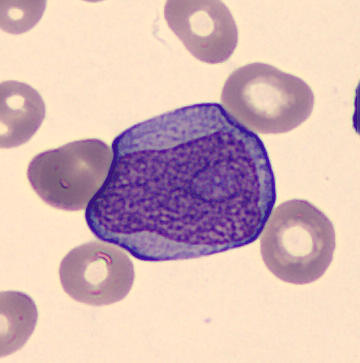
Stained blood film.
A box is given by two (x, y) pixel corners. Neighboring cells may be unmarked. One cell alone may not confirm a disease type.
(83, 100)-(279, 264): myeloblast